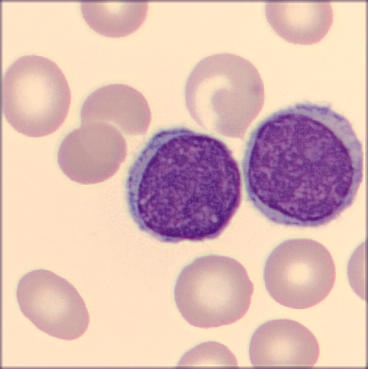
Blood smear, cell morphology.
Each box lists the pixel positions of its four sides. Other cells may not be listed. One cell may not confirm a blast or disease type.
Marginal zone lymphoma cell: left=125, top=125, right=242, bottom=244
Marginal zone lymphoma cell: left=242, top=100, right=361, bottom=228